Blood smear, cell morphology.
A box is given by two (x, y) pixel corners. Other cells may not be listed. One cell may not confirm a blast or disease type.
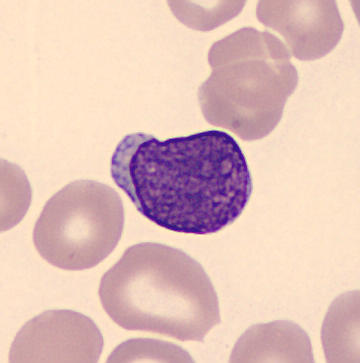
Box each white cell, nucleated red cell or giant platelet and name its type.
Mantle cell lymphoma cell: (110, 129)-(253, 236)